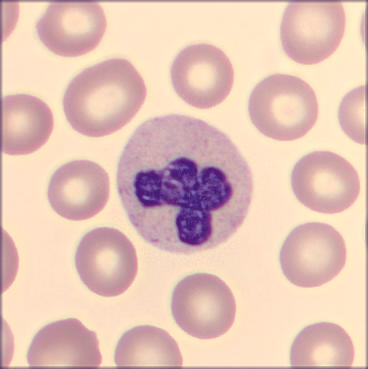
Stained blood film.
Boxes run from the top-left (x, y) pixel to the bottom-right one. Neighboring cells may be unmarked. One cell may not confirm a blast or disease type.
(114, 114) to (254, 256): neutrophil